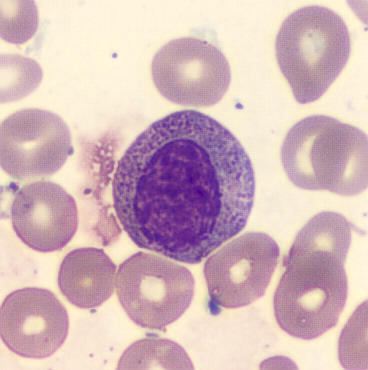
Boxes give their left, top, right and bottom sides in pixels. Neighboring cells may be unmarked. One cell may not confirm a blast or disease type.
Microscope photo of a blood film.
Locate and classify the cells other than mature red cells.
Myelocyte: left=112, top=109, right=257, bottom=265